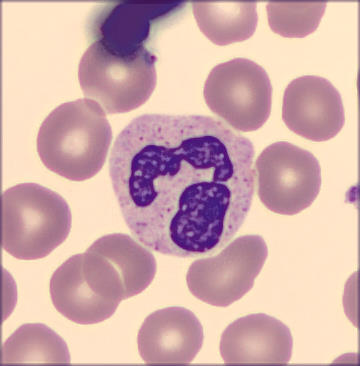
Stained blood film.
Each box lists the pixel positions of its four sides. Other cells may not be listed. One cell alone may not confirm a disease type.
Neutrophil: left=108, top=112, right=255, bottom=260